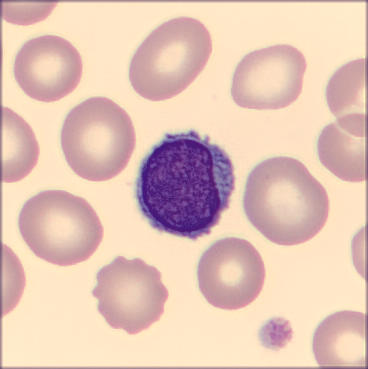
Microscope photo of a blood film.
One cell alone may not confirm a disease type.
Lymphocyte.